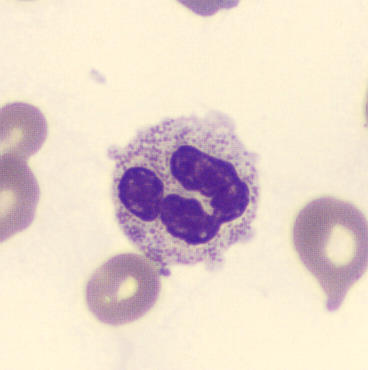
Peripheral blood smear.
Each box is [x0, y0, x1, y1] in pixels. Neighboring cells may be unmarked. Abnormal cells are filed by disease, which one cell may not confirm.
Neutrophil: [109, 111, 261, 273]